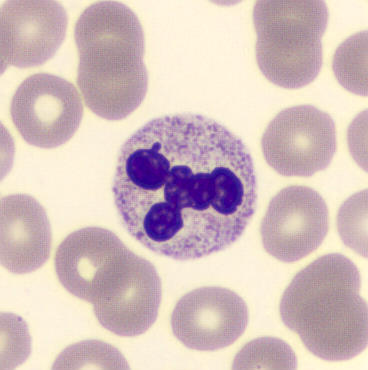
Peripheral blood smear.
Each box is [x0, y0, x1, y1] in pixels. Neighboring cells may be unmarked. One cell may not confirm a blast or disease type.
Neutrophil: [111, 110, 261, 263]